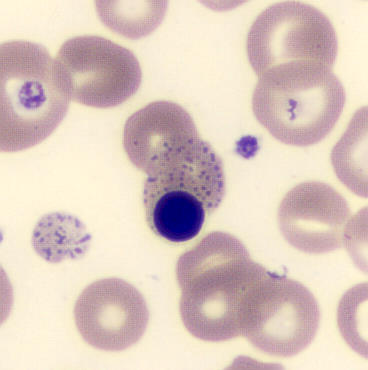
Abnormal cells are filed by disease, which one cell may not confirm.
Stained blood film.
Erythroblast.